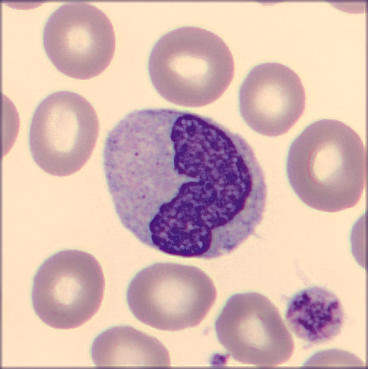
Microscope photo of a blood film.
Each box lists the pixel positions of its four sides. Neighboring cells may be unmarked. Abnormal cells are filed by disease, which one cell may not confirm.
Monocyte: left=101, top=104, right=267, bottom=259